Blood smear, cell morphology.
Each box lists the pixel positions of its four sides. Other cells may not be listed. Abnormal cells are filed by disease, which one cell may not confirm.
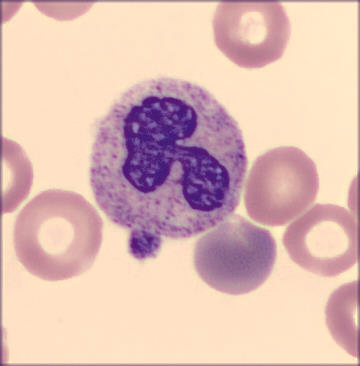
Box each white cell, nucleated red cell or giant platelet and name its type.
Neutrophil: left=87, top=75, right=247, bottom=241